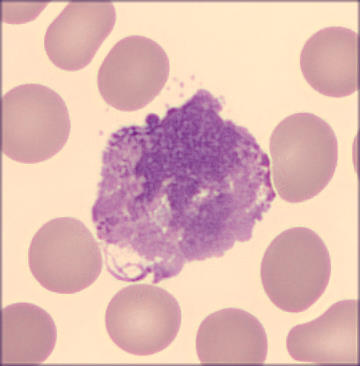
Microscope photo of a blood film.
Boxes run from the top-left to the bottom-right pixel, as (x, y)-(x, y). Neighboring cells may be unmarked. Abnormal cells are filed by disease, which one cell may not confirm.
Lysed cell: (92, 86)-(271, 284)